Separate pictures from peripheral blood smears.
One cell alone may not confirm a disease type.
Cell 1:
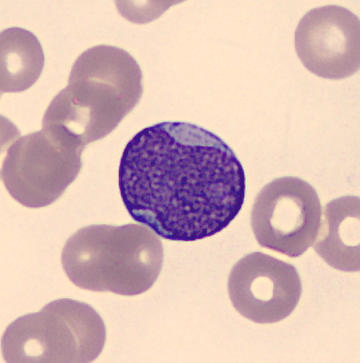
Myeloblast.
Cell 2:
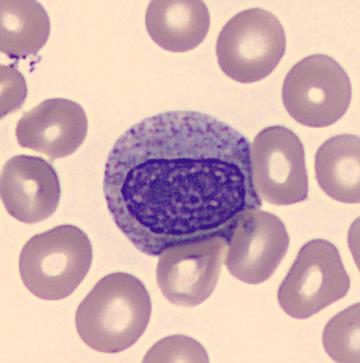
Myelocyte.
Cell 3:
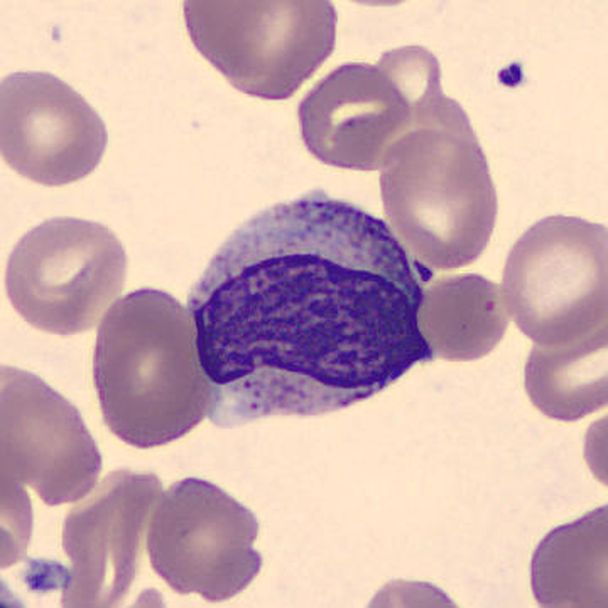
Large granular lymphocyte.
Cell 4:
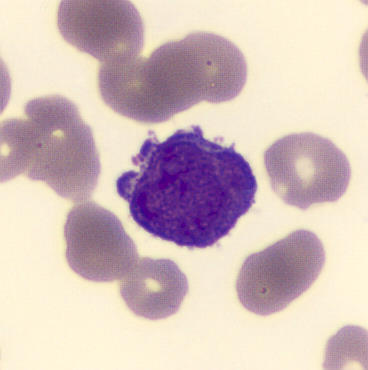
Acute promyelocytic leukemia (AML-M3) cell.